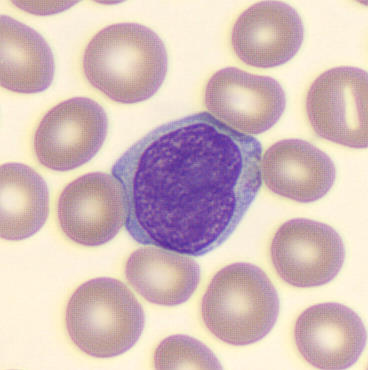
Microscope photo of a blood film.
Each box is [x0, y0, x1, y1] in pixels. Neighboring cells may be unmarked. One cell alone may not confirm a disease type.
Lymphoblast: [111, 108, 265, 257]